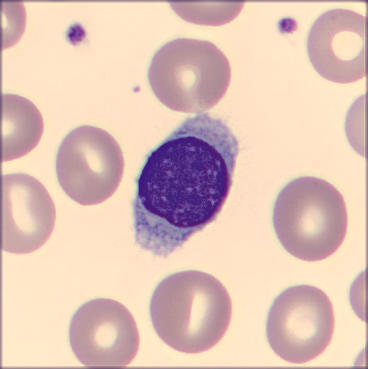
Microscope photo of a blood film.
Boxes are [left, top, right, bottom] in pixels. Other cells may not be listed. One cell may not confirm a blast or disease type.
Marginal zone lymphoma cell: [130, 114, 239, 259]